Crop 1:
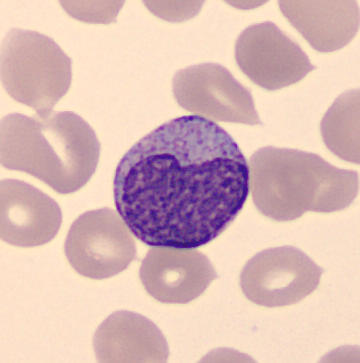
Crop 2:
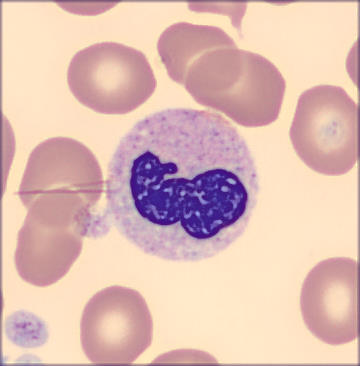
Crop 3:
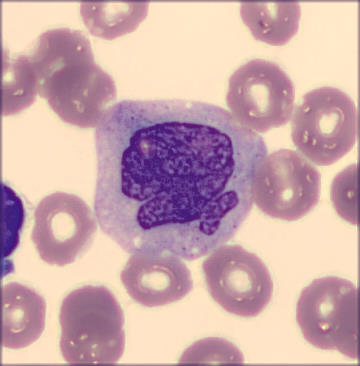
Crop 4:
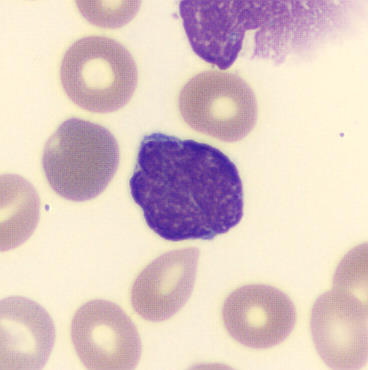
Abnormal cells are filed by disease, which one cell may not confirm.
Stained blood films; one typed cell per picture, not always from one patient.
Crop 1: myelocyte
Crop 2: neutrophil
Crop 3: monocyte
Crop 4: mantle cell lymphoma cell